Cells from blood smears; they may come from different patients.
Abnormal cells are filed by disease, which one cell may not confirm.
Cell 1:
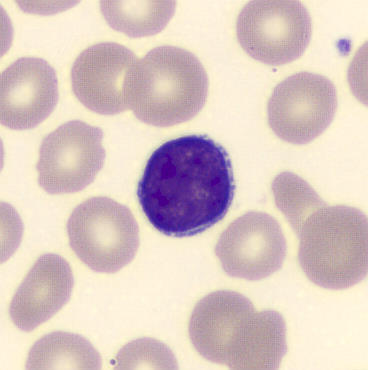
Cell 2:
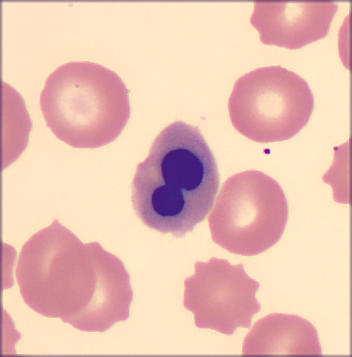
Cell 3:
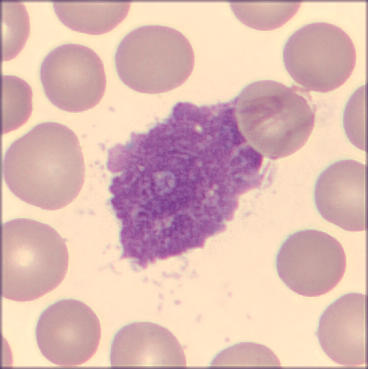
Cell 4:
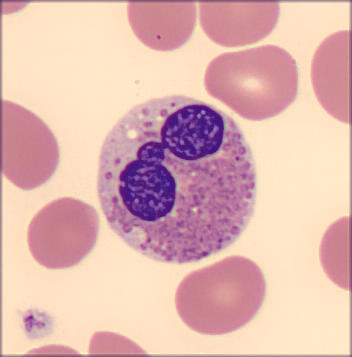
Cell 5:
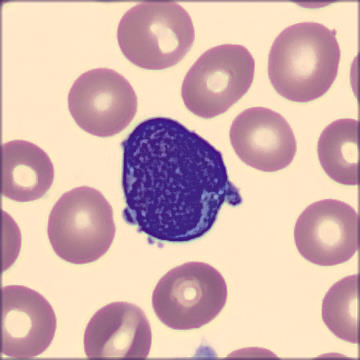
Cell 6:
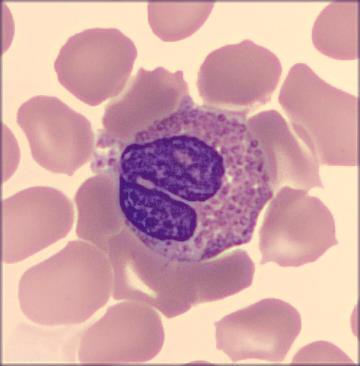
Cell 1: chronic lymphocytic leukemia cell
Cell 2: erythroblast
Cell 3: lysed cell
Cell 4: eosinophil
Cell 5: acute promyelocytic leukemia (AML-M3) cell
Cell 6: eosinophil